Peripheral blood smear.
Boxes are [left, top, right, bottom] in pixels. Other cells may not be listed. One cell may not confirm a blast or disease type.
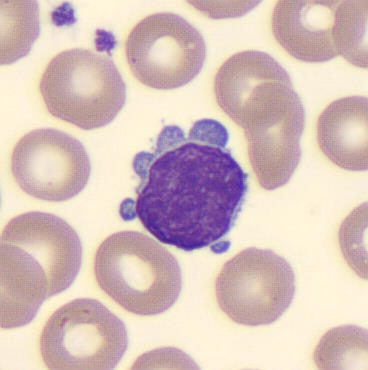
Marginal zone lymphoma cell: [128, 118, 250, 254]